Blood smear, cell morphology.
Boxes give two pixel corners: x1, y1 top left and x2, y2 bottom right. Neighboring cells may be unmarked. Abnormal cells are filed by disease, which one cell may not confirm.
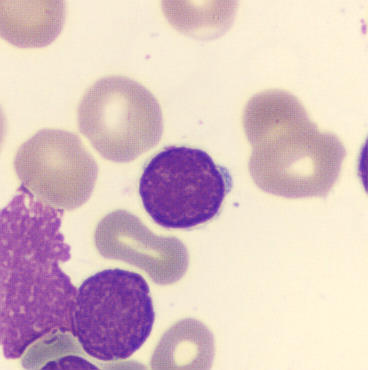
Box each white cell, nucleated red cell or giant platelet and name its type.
Lysed cell: x1=0 y1=198 x2=81 y2=345
Follicular lymphoma cell: x1=83 y1=267 x2=160 y2=342
Follicular lymphoma cell: x1=137 y1=141 x2=232 y2=232
Follicular lymphoma cell: x1=355 y1=117 x2=368 y2=211
4 cells are marked: follicular lymphoma cell (3) and lysed cell (1).